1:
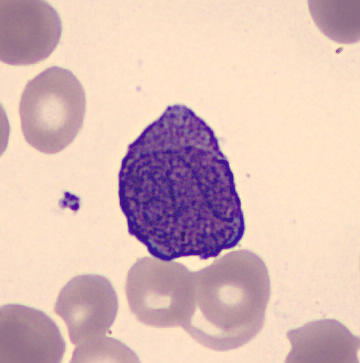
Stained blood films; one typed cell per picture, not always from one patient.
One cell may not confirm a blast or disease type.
Acute promyelocytic leukemia (AML-M3) cell.
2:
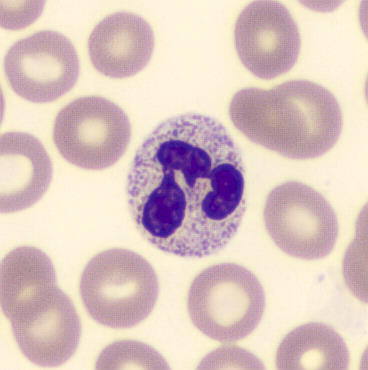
Neutrophil.
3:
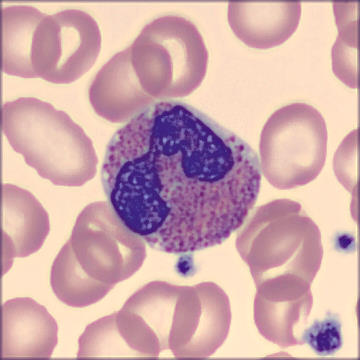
Eosinophil.
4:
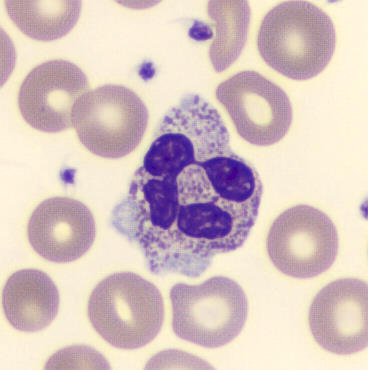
Neutrophil.
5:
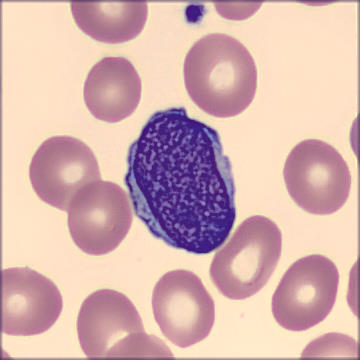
Undifferentiated blast.
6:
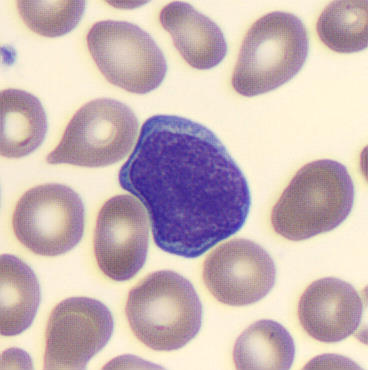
Undifferentiated blast.